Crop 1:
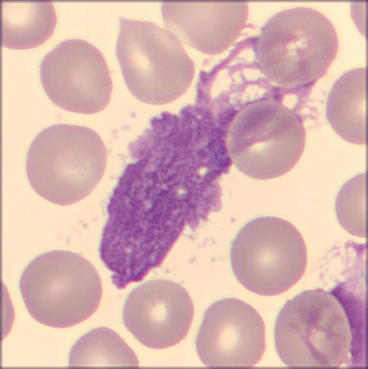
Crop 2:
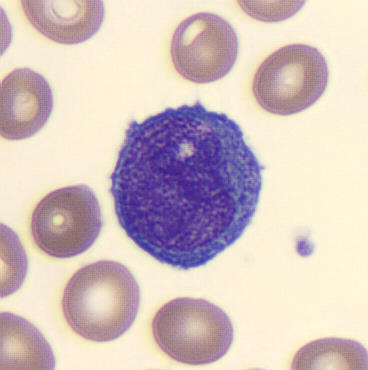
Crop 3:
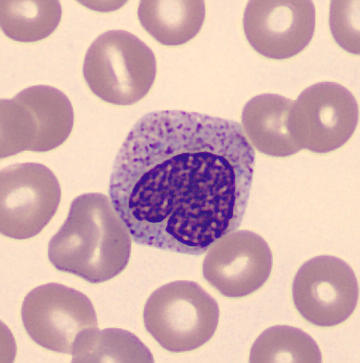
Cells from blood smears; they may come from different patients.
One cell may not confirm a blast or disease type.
Crop 1: lysed cell
Crop 2: monoblast
Crop 3: metamyelocyte